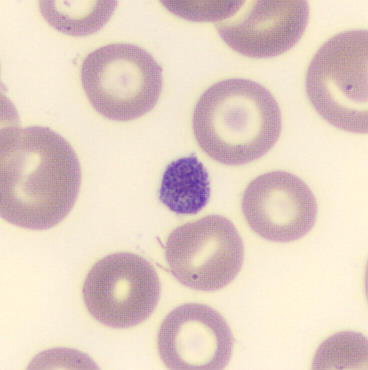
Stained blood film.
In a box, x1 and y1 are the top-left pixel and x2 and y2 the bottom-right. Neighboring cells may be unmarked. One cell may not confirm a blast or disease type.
x1=148 y1=133 x2=218 y2=215: giant platelet